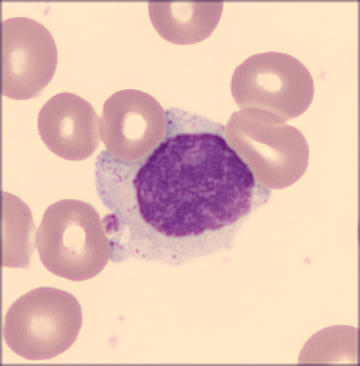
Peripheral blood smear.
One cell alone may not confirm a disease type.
Classified as a large granular lymphocyte.